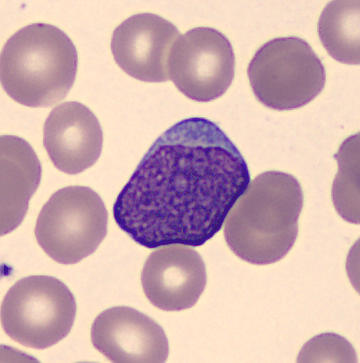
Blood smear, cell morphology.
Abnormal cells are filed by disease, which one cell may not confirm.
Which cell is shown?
This is a lymphoblast.